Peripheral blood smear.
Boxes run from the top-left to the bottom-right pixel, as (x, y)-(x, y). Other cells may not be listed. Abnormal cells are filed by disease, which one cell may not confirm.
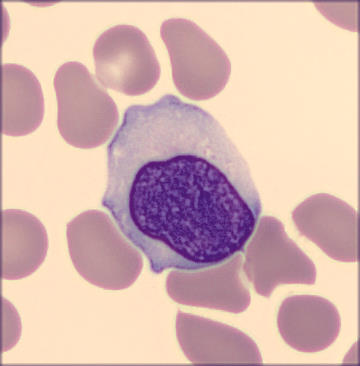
Hyperbasophilic/activated lymphocyte: (100, 96)-(261, 274)